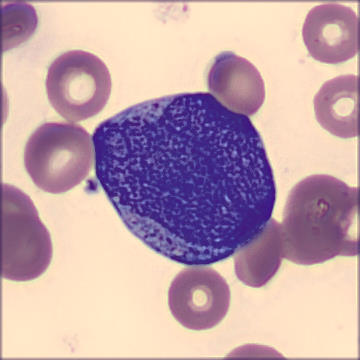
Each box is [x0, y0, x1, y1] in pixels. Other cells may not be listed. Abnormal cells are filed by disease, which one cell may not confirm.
Stained blood film.
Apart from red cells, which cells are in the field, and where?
Acute promyelocytic leukemia (AML-M3) cell: [91, 88, 277, 267]